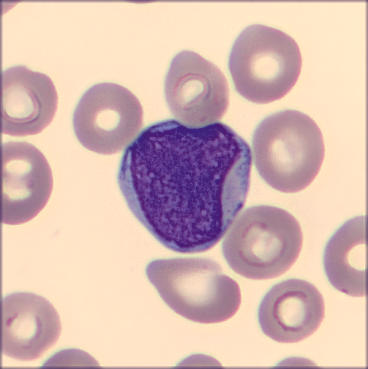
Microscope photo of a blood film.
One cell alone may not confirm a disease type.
Undifferentiated blast.